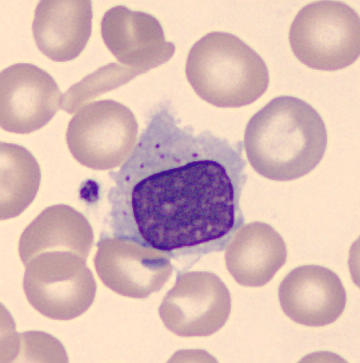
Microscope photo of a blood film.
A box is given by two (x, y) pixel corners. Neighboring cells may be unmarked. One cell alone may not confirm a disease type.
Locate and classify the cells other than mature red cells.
Large granular lymphocyte: (107, 112)-(246, 267)